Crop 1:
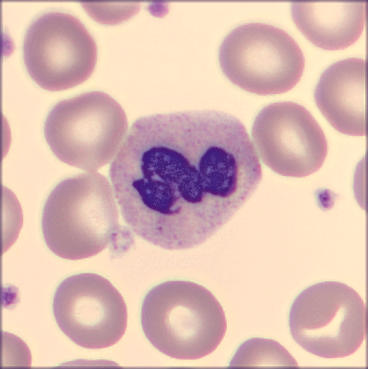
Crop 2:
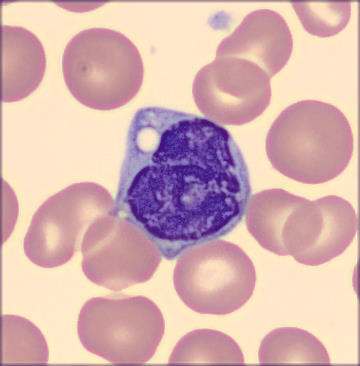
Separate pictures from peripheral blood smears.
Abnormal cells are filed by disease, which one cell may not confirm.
Crop 1: neutrophil
Crop 2: follicular lymphoma cell